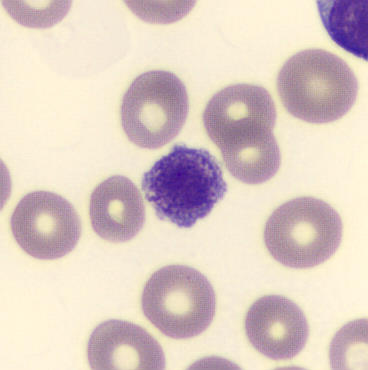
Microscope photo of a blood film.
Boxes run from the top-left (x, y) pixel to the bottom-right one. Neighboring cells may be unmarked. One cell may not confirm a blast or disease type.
Giant platelet: (138, 142) to (229, 229)